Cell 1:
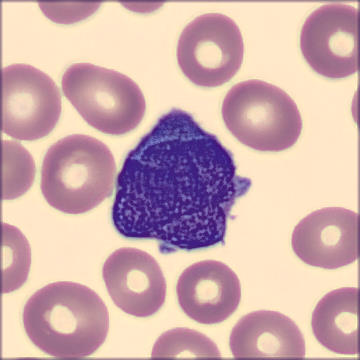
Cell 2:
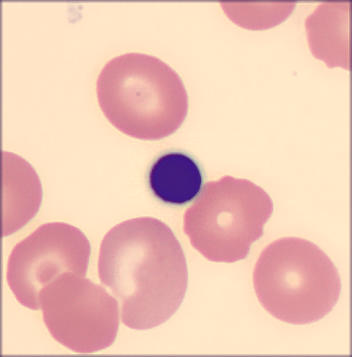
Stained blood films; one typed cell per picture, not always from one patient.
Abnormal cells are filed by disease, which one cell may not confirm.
Cell 1: acute promyelocytic leukemia (AML-M3) cell
Cell 2: erythroblast